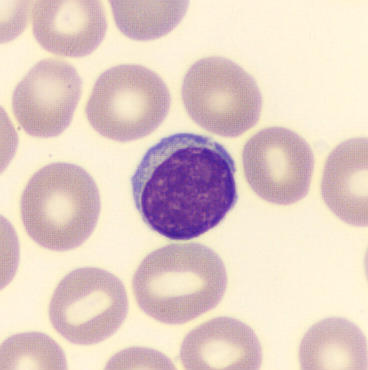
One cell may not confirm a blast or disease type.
Microscope photo of a blood film.
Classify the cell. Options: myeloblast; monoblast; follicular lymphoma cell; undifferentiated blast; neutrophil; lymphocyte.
This is a lymphocyte.